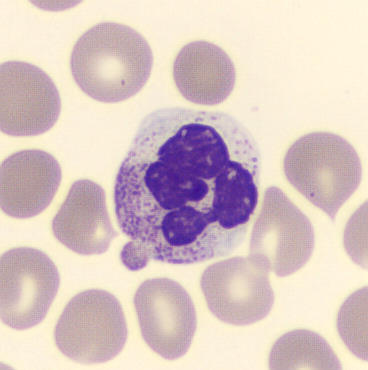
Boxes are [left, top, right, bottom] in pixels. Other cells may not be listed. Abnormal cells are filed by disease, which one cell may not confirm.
Blood smear, cell morphology.
Neutrophil: [111, 106, 262, 267]